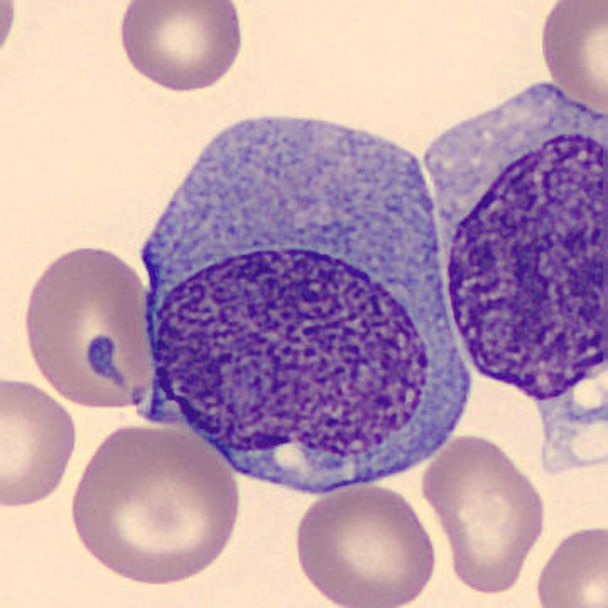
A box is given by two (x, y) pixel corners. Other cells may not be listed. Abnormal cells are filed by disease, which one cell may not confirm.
Stained blood film.
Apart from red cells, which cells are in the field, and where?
Monoblast: (143, 107)-(490, 493)
Monoblast: (432, 84)-(592, 400)